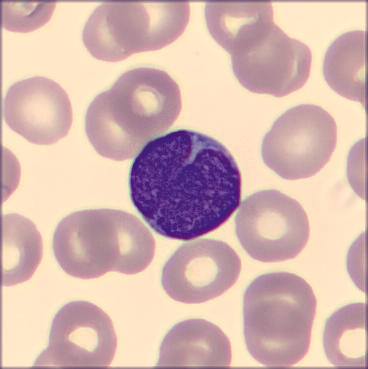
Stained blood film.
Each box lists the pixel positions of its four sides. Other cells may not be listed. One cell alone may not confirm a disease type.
Lymphoblast: left=128, top=127, right=242, bottom=240